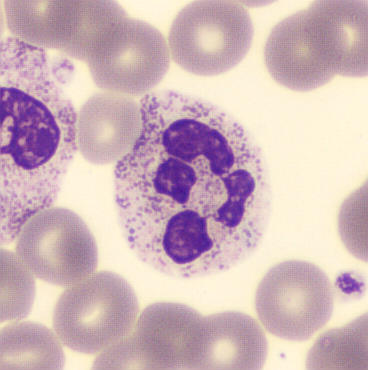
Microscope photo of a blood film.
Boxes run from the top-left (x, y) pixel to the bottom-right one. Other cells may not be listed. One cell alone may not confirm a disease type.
Neutrophil: (113, 88) to (271, 282)